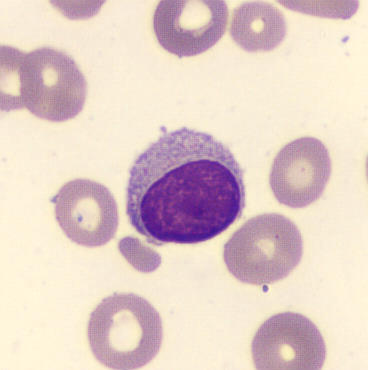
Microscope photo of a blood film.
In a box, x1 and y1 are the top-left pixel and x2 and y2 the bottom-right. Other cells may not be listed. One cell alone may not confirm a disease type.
Lymphocyte: x1=124 y1=126 x2=247 y2=246